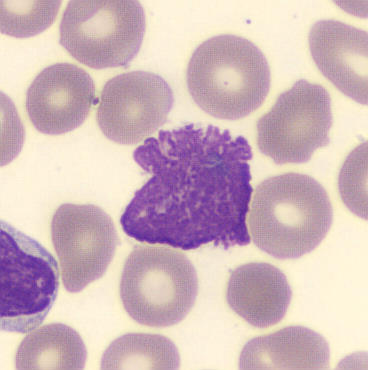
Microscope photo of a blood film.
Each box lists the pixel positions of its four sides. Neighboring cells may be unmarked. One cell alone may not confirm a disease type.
left=118, top=118, right=257, bottom=253: lysed cell